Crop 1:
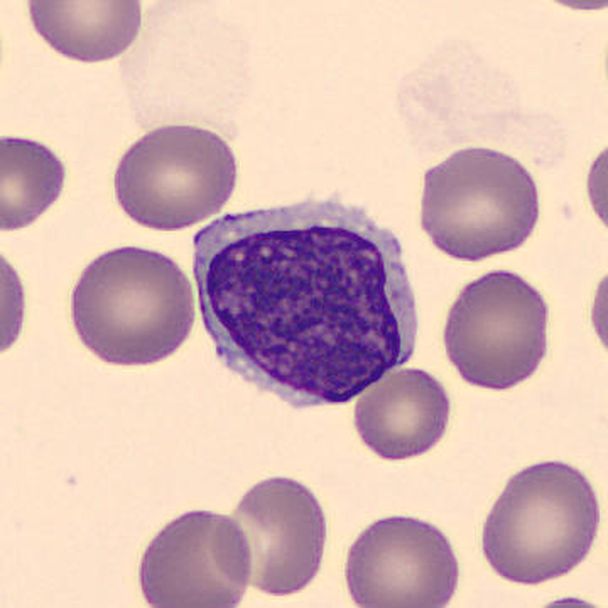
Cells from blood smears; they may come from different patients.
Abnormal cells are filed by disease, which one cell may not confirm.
Marginal zone lymphoma cell.
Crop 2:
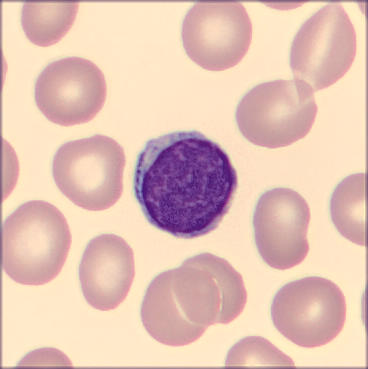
Lymphocyte.